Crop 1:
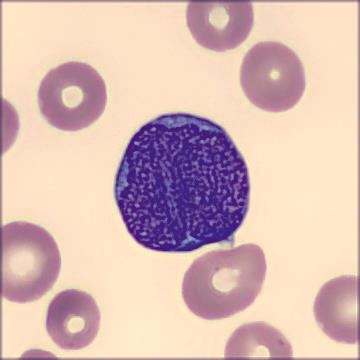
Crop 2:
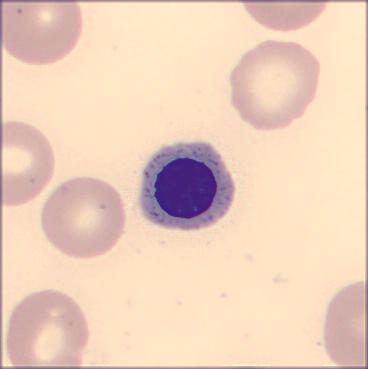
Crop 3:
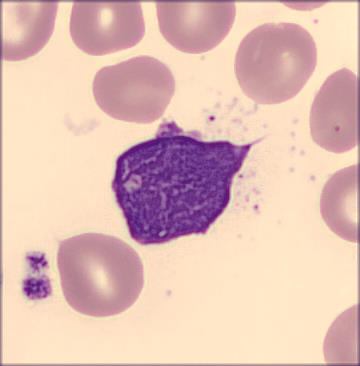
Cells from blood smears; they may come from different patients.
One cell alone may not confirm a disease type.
Crop 1: undifferentiated blast
Crop 2: erythroblast
Crop 3: lysed cell